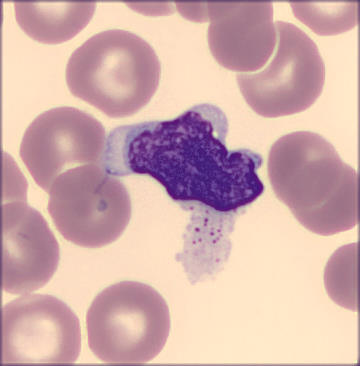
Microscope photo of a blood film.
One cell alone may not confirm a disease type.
Large granular lymphocyte.